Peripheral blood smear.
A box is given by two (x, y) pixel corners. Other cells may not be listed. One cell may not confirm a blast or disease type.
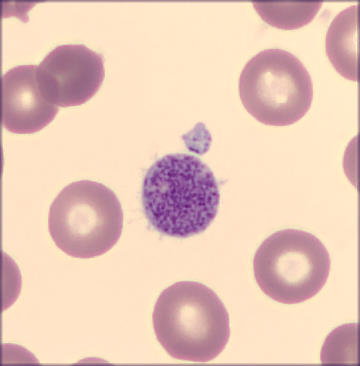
Giant platelet: (137, 151)-(222, 238)